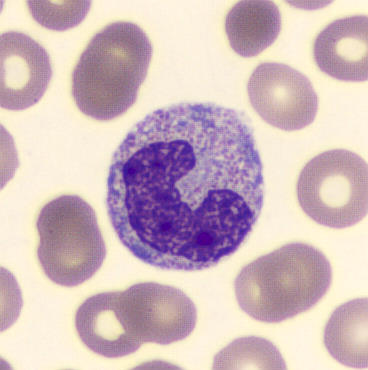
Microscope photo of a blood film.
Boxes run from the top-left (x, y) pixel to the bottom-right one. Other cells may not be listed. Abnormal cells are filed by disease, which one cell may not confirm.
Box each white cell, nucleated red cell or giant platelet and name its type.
Metamyelocyte: (101, 99) to (268, 274)